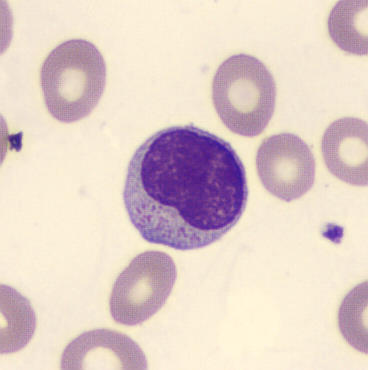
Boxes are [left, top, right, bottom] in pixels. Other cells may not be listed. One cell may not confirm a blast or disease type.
Peripheral blood smear.
[121, 123, 250, 252]: large granular lymphocyte